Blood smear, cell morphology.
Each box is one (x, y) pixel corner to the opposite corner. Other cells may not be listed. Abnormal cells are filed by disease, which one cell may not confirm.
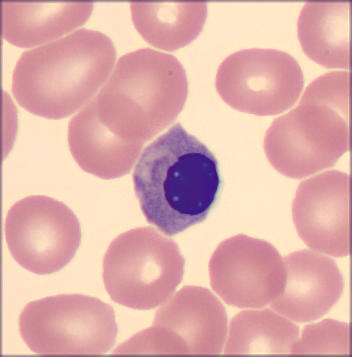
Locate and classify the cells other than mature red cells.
Erythroblast: (133, 124) to (222, 234)